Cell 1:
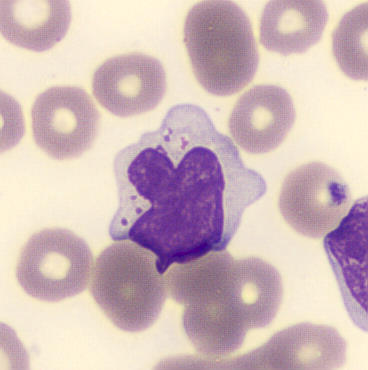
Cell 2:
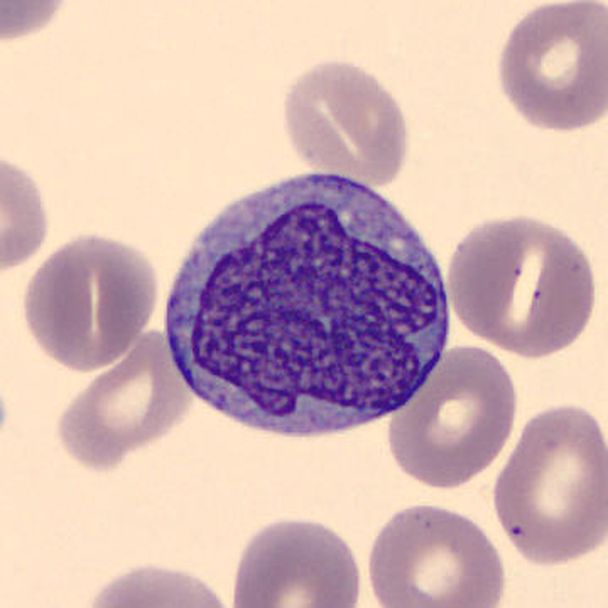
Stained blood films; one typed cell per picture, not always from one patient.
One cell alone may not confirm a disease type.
Cell 1: large granular lymphocyte
Cell 2: monocyte